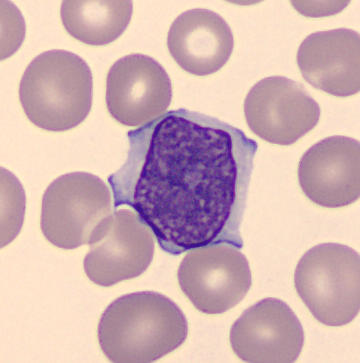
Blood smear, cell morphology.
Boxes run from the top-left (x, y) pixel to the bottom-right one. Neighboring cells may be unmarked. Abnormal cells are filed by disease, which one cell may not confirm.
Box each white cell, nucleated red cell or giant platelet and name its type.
Hyperbasophilic/activated lymphocyte: (113, 106) to (255, 256)